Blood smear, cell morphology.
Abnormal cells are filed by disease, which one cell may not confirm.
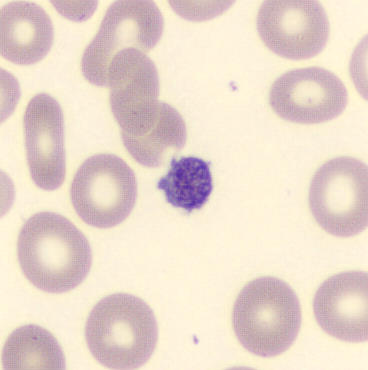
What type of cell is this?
The cell is a giant platelet.